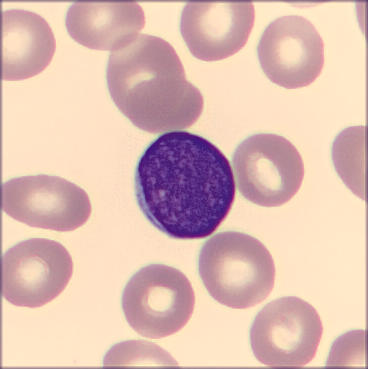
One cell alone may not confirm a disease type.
Microscope photo of a blood film.
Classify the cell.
Lymphocyte.